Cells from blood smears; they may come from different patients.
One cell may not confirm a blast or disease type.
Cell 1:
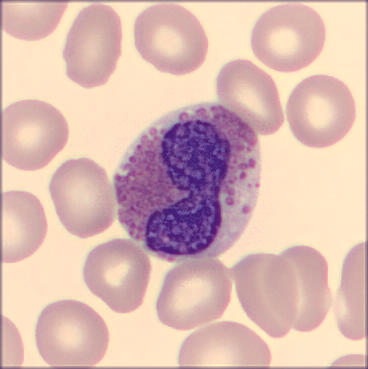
Eosinophil.
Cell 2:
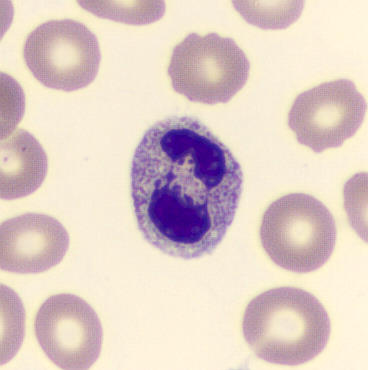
Neutrophil.